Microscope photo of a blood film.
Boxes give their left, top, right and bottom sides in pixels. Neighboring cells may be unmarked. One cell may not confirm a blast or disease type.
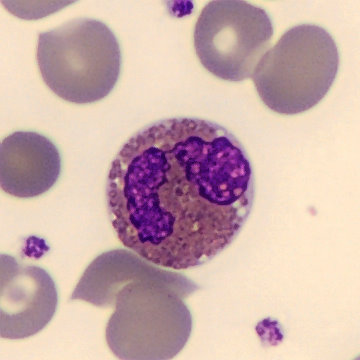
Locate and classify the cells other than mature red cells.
Eosinophil: left=103, top=114, right=258, bottom=270